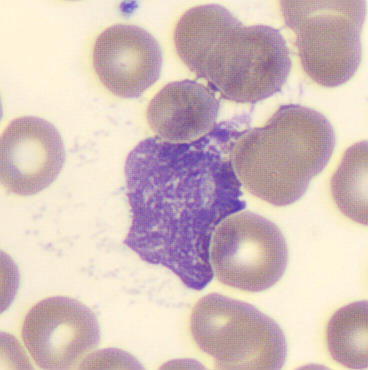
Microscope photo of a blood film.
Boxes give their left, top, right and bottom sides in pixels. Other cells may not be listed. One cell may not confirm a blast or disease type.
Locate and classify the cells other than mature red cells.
Lysed cell: left=119, top=124, right=249, bottom=294